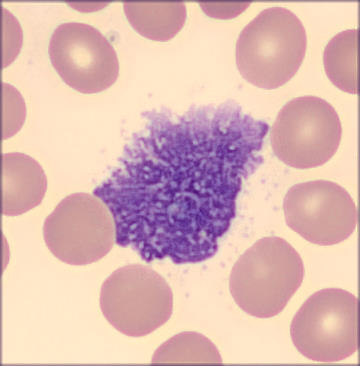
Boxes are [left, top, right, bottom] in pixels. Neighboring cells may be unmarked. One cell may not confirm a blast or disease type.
Peripheral blood smear.
Lysed cell: [92, 100, 267, 267]